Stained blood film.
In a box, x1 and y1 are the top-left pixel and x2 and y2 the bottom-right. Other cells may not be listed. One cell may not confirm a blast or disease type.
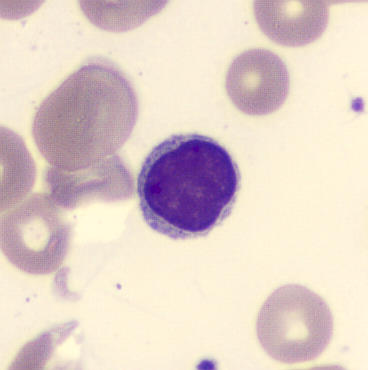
Lymphocyte: x1=135 y1=129 x2=241 y2=242